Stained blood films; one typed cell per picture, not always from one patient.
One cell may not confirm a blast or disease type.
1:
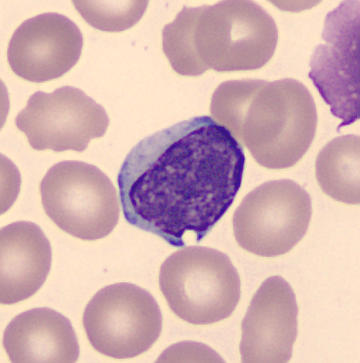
Chronic lymphocytic leukemia cell.
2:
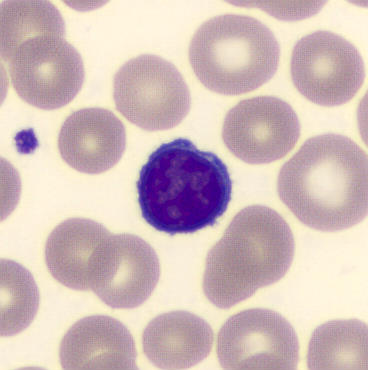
Lymphocyte.
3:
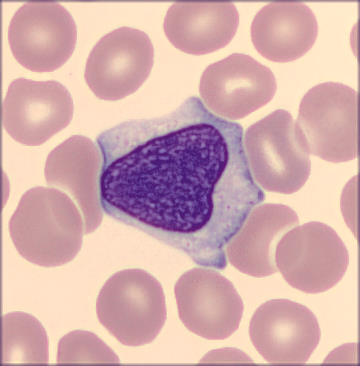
Hyperbasophilic/activated lymphocyte.
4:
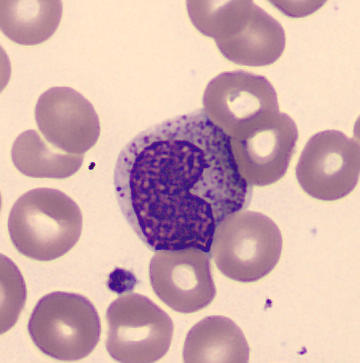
Metamyelocyte.
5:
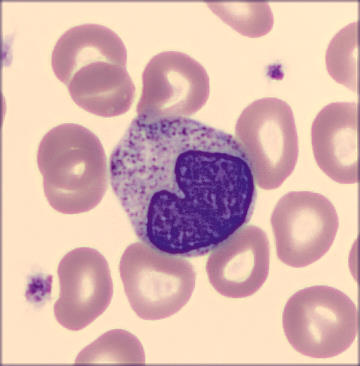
Metamyelocyte.
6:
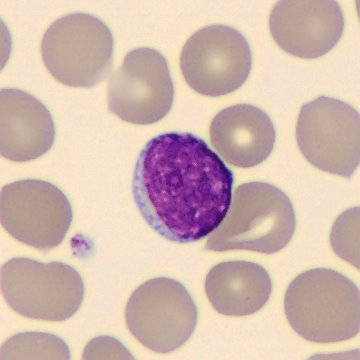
Chronic lymphocytic leukemia cell.